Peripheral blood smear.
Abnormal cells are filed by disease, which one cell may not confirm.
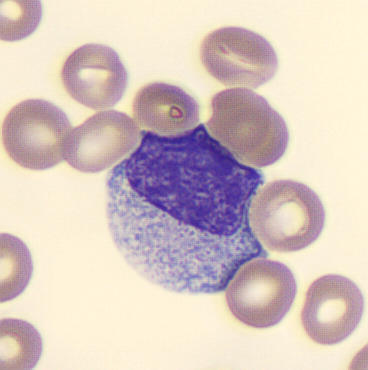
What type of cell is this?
The cell is a myelocyte.